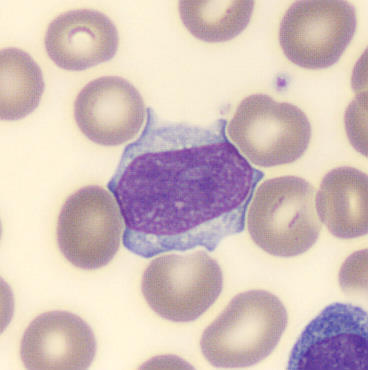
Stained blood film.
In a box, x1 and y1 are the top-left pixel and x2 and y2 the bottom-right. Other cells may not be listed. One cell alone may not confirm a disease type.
x1=104 y1=118 x2=262 y2=263: hyperbasophilic/activated lymphocyte